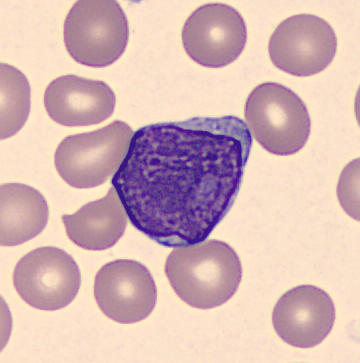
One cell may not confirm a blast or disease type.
Stained blood film.
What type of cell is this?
Lymphoblast.